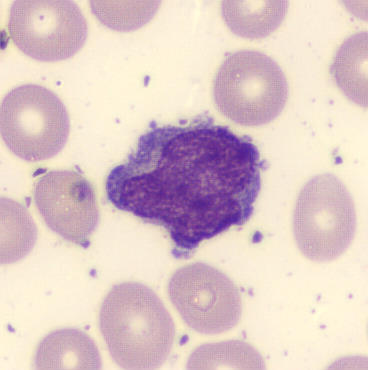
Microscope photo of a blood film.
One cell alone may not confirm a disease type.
Classified as a lymphoblast.